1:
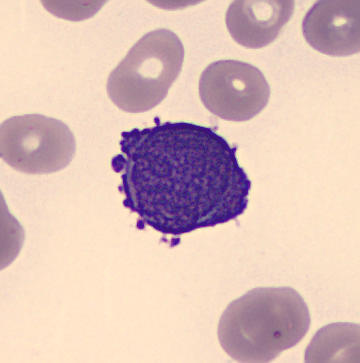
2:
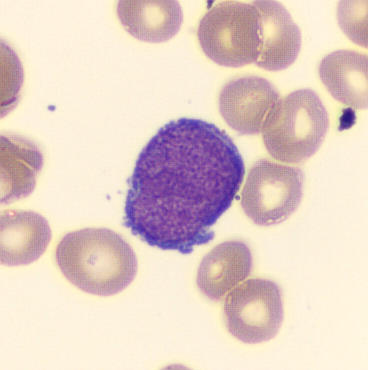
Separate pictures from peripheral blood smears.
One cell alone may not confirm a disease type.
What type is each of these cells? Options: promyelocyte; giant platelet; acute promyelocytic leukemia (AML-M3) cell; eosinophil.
1: acute promyelocytic leukemia (AML-M3) cell
2: acute promyelocytic leukemia (AML-M3) cell